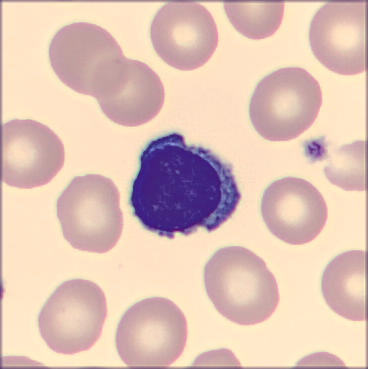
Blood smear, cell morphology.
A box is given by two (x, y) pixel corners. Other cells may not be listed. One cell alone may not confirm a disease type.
Chronic lymphocytic leukemia cell: (128, 129)-(241, 239)